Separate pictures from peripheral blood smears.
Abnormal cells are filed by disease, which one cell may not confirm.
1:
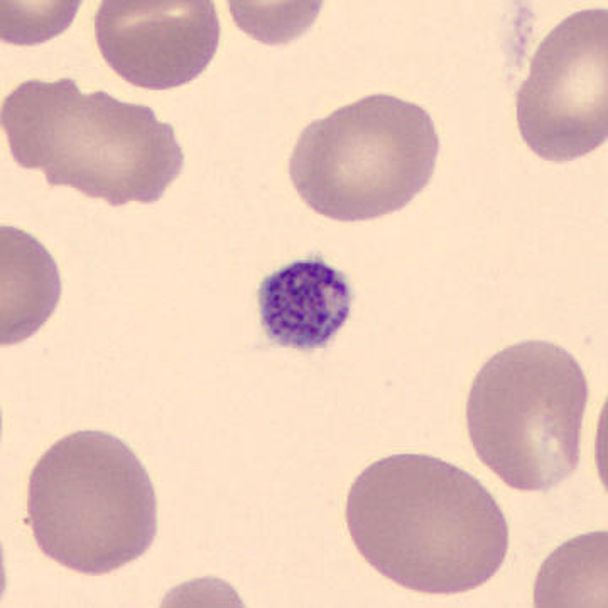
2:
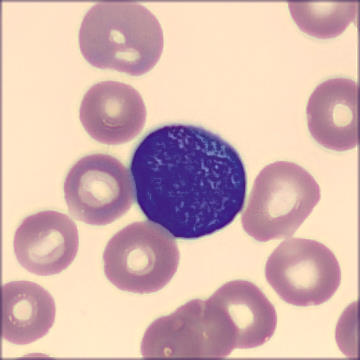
1: giant platelet
2: undifferentiated blast